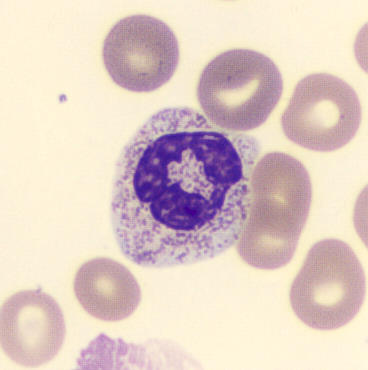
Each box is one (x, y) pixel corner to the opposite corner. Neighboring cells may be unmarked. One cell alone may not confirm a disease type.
Peripheral blood smear.
Neutrophil: (105, 106) to (255, 270)